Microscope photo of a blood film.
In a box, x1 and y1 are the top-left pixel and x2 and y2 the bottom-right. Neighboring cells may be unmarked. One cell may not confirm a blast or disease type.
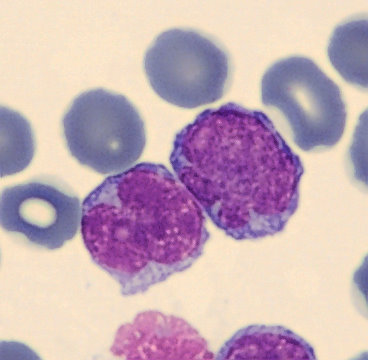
Chronic lymphocytic leukemia cell: x1=78 y1=158 x2=210 y2=295
Chronic lymphocytic leukemia cell: x1=167 y1=100 x2=304 y2=240
Chronic lymphocytic leukemia cell: x1=214 y1=321 x2=318 y2=360
3 cells are marked: chronic lymphocytic leukemia cell (3).